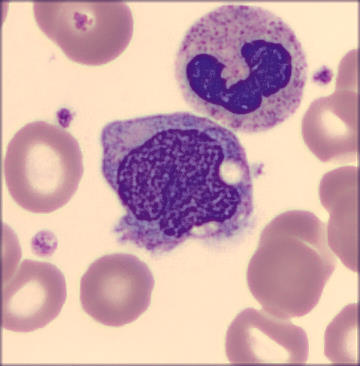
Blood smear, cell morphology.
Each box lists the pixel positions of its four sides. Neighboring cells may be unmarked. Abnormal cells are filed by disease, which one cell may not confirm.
left=98, top=107, right=255, bottom=257: monocyte
left=173, top=3, right=309, bottom=135: neutrophil